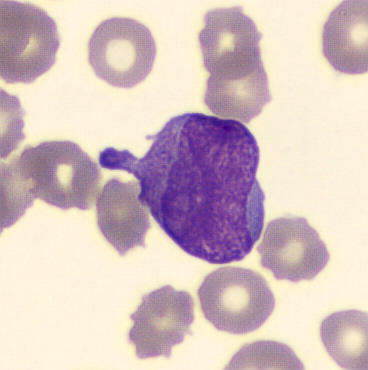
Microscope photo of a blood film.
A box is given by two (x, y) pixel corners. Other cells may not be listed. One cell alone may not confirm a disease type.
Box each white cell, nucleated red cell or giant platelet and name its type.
Acute promyelocytic leukemia (AML-M3) cell: (136, 110)-(269, 265)